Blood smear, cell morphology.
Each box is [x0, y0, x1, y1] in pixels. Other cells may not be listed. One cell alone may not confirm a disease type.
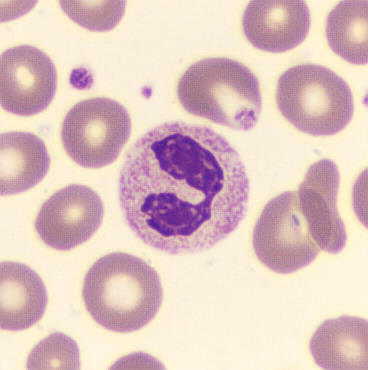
[115, 119, 251, 258]: neutrophil